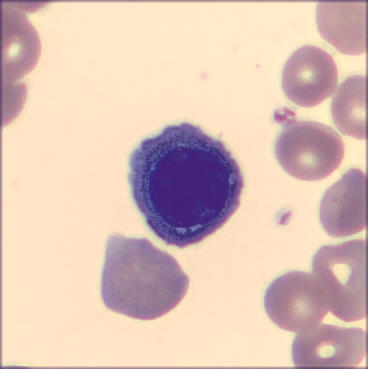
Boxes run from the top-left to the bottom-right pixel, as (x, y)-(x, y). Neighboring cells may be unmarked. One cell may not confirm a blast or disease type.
Peripheral blood smear.
Erythroblast: (127, 119)-(244, 248)